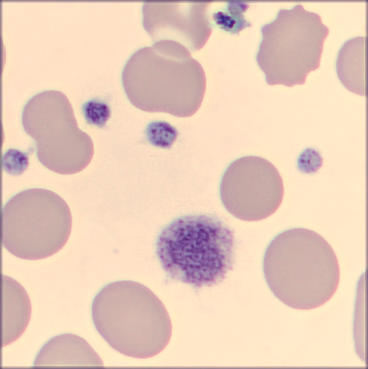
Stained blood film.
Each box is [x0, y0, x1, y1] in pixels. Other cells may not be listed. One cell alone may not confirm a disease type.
[153, 210, 236, 287]: giant platelet